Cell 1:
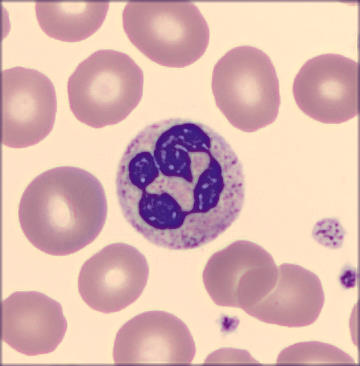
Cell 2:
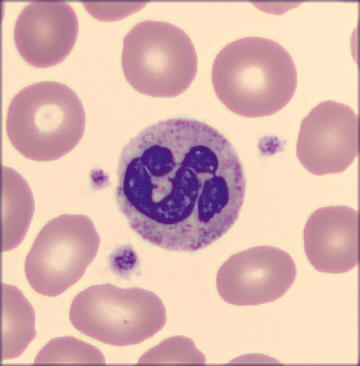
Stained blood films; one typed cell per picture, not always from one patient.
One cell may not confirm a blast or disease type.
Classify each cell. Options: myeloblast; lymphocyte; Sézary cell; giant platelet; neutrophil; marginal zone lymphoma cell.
Cell 1: neutrophil
Cell 2: neutrophil